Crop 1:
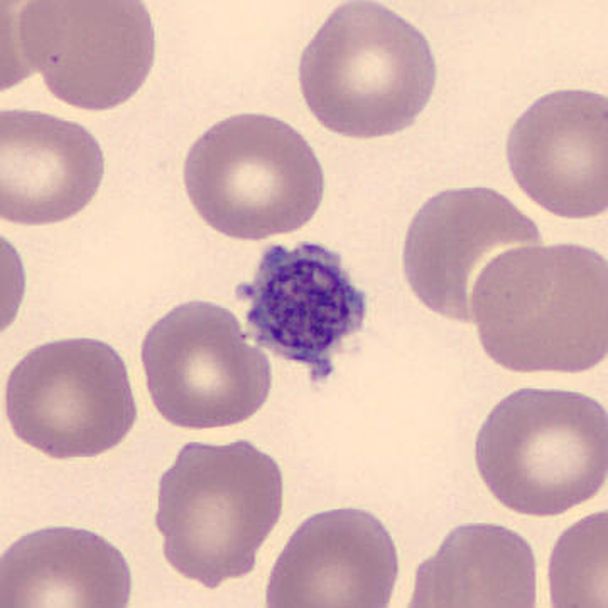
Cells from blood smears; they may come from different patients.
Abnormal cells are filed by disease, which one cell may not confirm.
Giant platelet.
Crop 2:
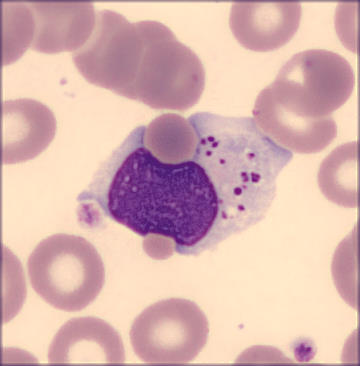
Large granular lymphocyte.